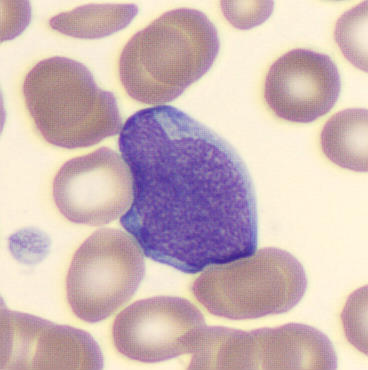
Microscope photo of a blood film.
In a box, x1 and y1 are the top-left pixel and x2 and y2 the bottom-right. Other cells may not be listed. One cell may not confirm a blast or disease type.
x1=113 y1=100 x2=262 y2=277: undifferentiated blast